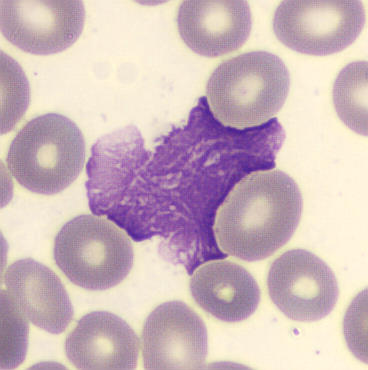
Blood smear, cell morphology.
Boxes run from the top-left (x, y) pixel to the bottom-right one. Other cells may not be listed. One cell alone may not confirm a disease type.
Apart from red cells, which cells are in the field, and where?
Lysed cell: (85, 102) to (291, 276)